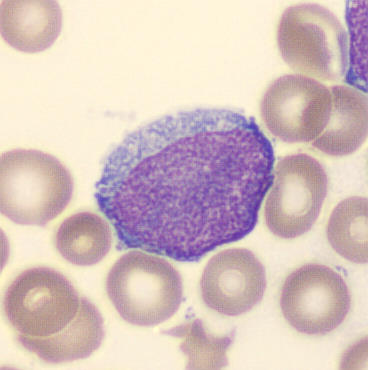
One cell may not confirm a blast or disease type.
Stained blood film.
Cell type: monoblast.